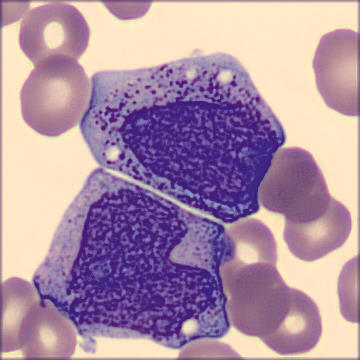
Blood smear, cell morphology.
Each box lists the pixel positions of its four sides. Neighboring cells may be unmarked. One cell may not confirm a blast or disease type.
Acute promyelocytic leukemia (AML-M3) cell: left=37, top=173, right=230, bottom=346
Acute promyelocytic leukemia (AML-M3) cell: left=86, top=53, right=279, bottom=222